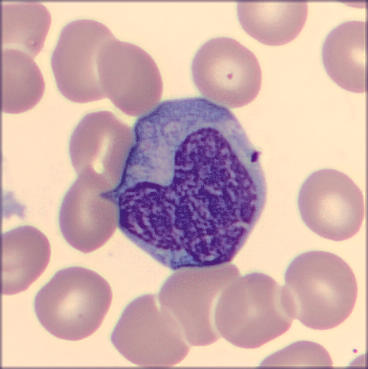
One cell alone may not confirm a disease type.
Stained blood film.
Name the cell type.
Hyperbasophilic/activated lymphocyte.